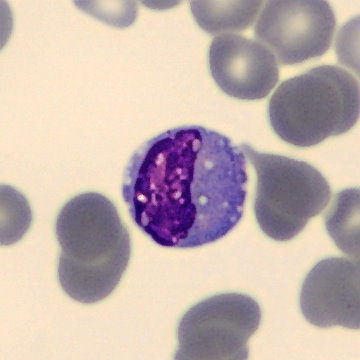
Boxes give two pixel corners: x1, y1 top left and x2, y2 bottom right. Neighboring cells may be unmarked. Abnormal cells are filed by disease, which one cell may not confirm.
Blood smear, cell morphology.
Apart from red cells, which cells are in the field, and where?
Erythroblast: x1=121 y1=120 x2=252 y2=253